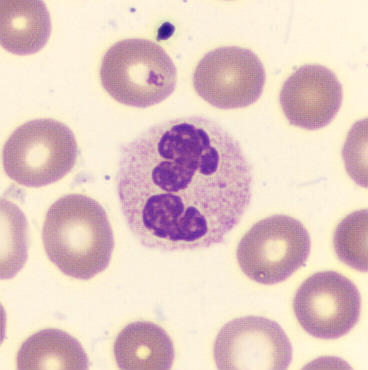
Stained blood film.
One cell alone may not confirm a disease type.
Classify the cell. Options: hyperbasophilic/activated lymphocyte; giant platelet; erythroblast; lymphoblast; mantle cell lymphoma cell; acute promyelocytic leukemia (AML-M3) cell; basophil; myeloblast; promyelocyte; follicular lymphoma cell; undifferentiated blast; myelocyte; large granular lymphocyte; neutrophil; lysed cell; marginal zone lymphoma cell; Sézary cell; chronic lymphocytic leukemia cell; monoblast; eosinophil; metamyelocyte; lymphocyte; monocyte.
Neutrophil.